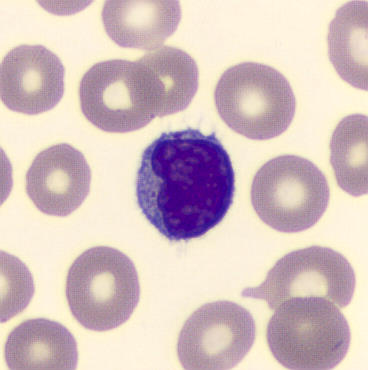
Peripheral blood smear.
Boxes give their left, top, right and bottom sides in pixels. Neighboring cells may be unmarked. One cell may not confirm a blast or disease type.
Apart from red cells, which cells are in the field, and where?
Lymphocyte: left=133, top=126, right=237, bottom=242